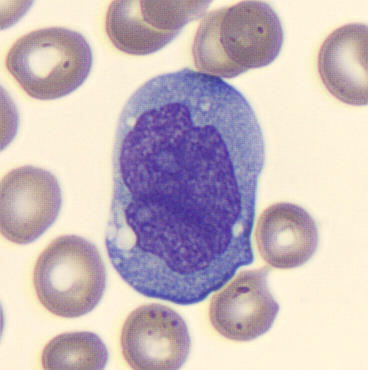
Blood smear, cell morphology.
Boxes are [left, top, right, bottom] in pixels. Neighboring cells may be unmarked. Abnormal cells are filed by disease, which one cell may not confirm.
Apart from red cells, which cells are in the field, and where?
Monoblast: [100, 63, 270, 304]